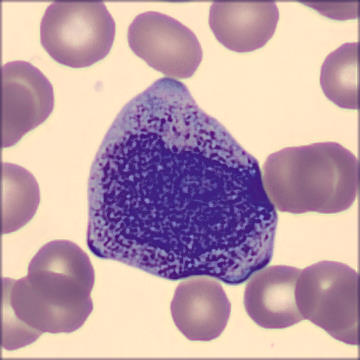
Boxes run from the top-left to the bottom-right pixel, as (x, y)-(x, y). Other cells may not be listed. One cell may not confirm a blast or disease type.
Microscope photo of a blood film.
Acute promyelocytic leukemia (AML-M3) cell: (85, 77)-(276, 288)